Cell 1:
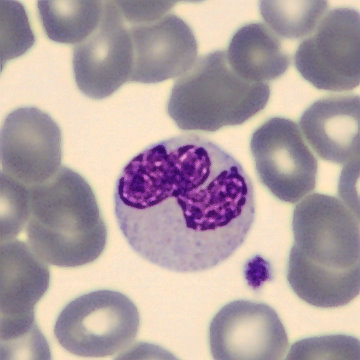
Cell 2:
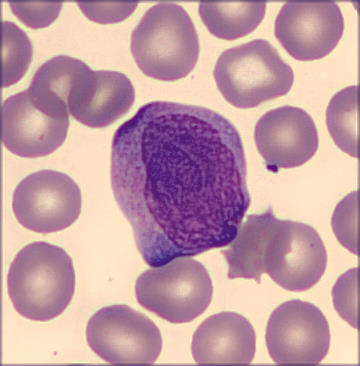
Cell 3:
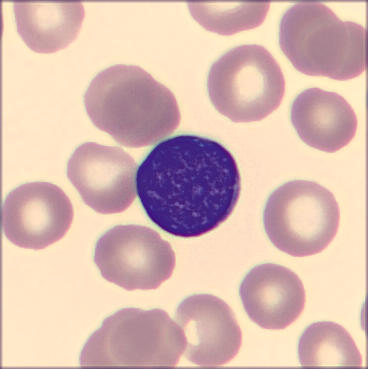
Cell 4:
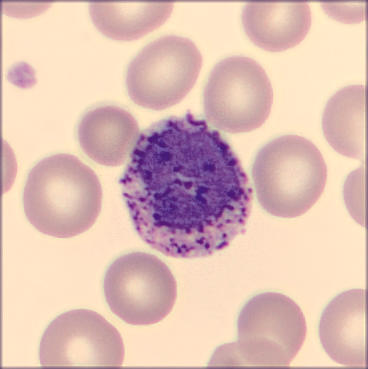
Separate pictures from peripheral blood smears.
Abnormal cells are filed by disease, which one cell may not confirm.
Cell 1: neutrophil
Cell 2: acute promyelocytic leukemia (AML-M3) cell
Cell 3: lymphoblast
Cell 4: basophil